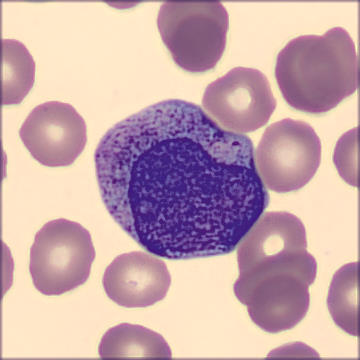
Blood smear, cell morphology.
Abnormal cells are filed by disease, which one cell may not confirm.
Classified as an acute promyelocytic leukemia (AML-M3) cell.